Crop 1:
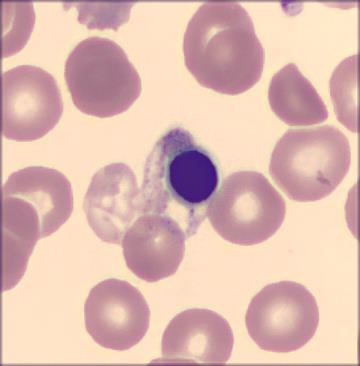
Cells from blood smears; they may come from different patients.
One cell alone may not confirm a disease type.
Erythroblast.
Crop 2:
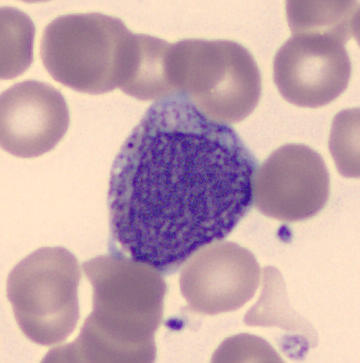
Promyelocyte.
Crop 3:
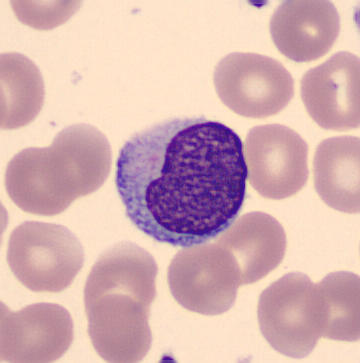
Hyperbasophilic/activated lymphocyte.